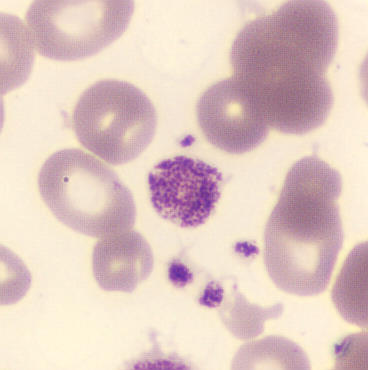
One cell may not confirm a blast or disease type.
Microscope photo of a blood film.
Classified as a giant platelet.